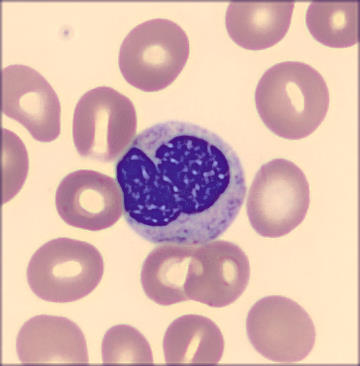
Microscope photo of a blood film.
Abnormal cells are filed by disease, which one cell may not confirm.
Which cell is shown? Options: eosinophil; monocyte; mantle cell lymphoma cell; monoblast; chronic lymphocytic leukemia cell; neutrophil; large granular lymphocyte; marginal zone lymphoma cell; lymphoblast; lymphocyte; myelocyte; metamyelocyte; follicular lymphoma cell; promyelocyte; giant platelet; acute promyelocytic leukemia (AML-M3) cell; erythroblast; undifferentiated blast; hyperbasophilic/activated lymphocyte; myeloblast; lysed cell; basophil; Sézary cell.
Metamyelocyte.